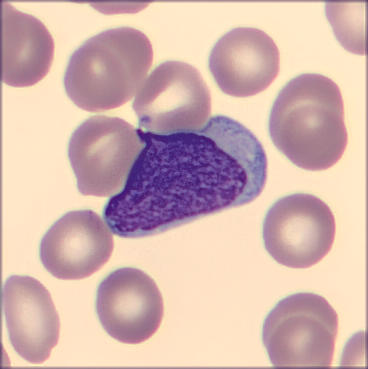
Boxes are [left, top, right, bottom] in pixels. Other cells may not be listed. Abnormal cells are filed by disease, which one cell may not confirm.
Blood smear, cell morphology.
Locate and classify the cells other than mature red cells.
Myeloblast: [104, 113, 267, 241]